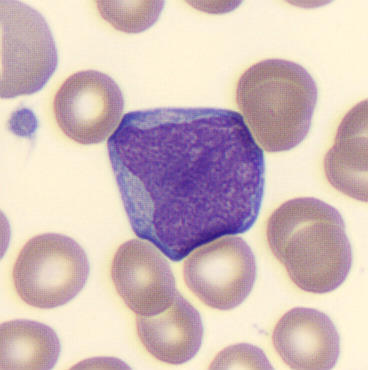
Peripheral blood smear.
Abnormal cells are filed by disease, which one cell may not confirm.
This is a myeloblast.